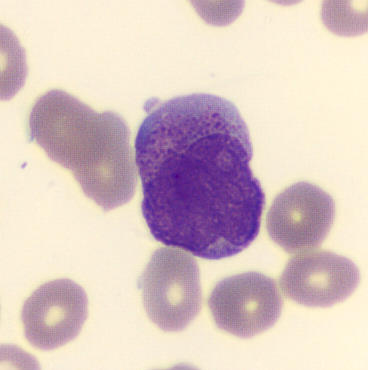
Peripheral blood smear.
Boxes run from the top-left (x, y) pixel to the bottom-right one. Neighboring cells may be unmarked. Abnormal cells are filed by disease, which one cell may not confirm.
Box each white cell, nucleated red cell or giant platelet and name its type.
Acute promyelocytic leukemia (AML-M3) cell: (130, 92) to (266, 261)